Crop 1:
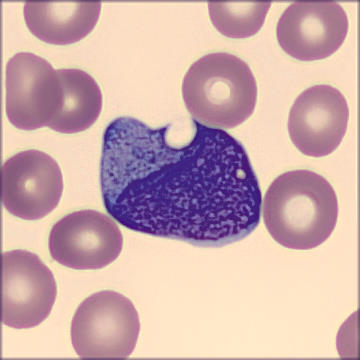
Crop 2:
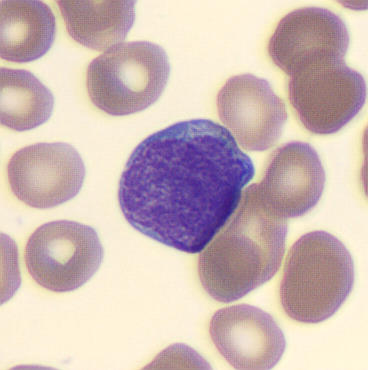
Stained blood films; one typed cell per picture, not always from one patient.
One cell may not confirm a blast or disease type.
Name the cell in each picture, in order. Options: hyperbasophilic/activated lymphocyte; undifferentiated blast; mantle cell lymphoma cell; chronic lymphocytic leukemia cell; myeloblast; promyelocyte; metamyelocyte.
Crop 1: myeloblast
Crop 2: undifferentiated blast